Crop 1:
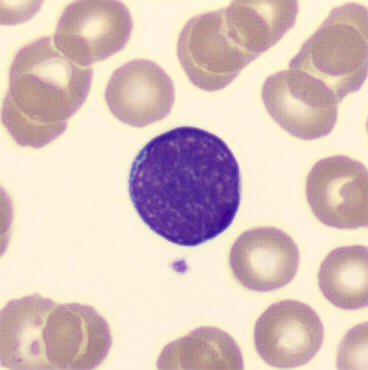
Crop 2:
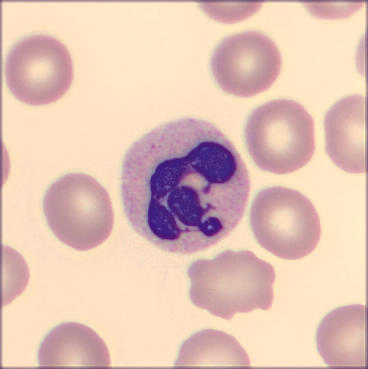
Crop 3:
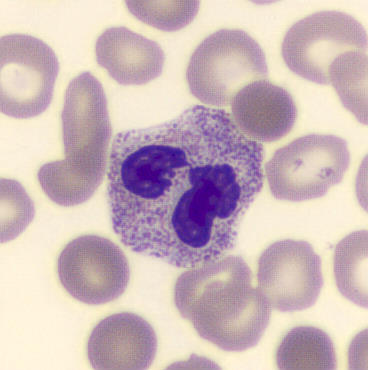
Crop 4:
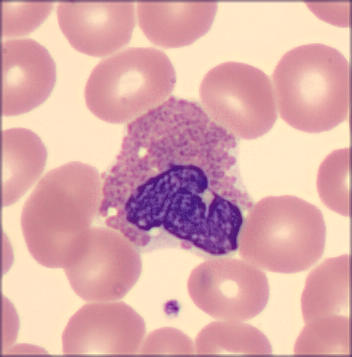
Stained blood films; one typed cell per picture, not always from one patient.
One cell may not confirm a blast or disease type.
Crop 1: mantle cell lymphoma cell
Crop 2: neutrophil
Crop 3: neutrophil
Crop 4: eosinophil